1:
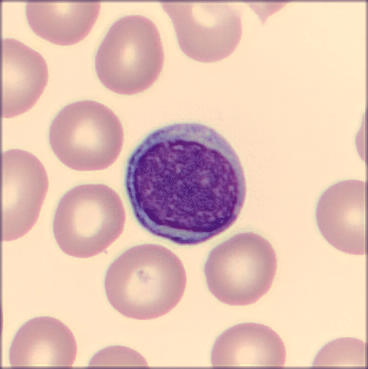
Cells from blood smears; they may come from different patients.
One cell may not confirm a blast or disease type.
Lymphocyte.
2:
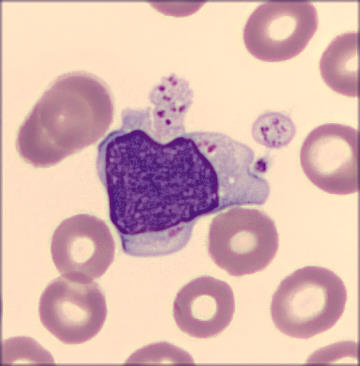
Large granular lymphocyte.